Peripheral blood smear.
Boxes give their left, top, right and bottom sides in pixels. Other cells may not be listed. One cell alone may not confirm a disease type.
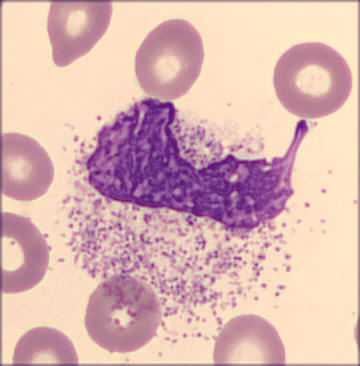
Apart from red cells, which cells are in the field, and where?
Lysed cell: left=62, top=103, right=334, bottom=271